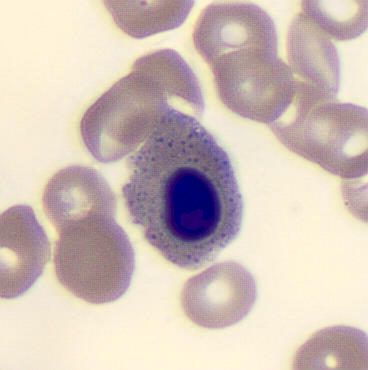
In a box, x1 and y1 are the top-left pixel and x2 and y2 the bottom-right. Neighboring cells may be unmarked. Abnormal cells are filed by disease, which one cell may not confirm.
Microscope photo of a blood film.
Erythroblast: x1=122 y1=109 x2=251 y2=270